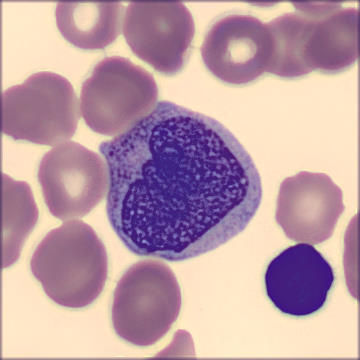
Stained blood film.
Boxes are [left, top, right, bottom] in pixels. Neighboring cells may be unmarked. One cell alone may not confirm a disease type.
[98, 101, 264, 262]: acute promyelocytic leukemia (AML-M3) cell